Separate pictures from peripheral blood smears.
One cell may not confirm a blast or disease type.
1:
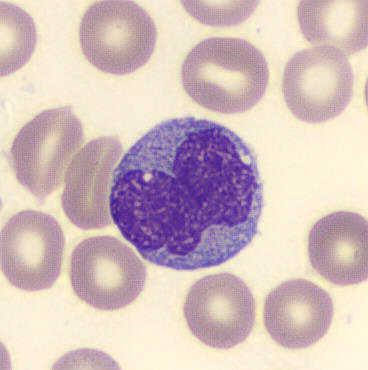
Monocyte.
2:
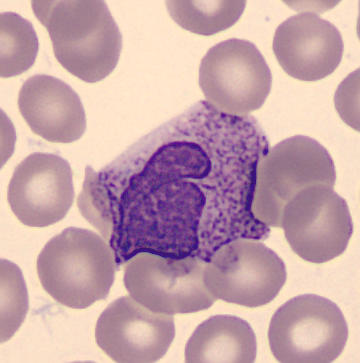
Metamyelocyte.
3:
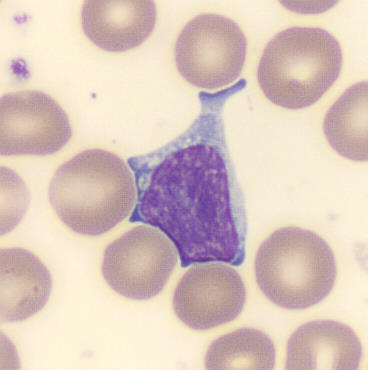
Hyperbasophilic/activated lymphocyte.